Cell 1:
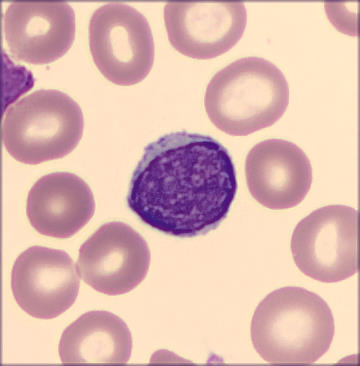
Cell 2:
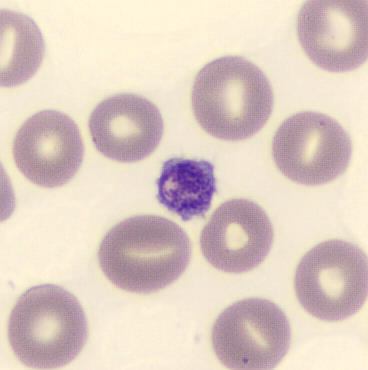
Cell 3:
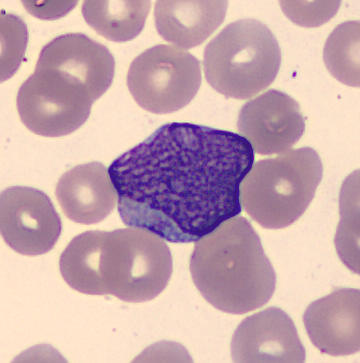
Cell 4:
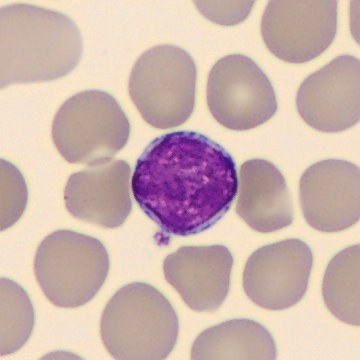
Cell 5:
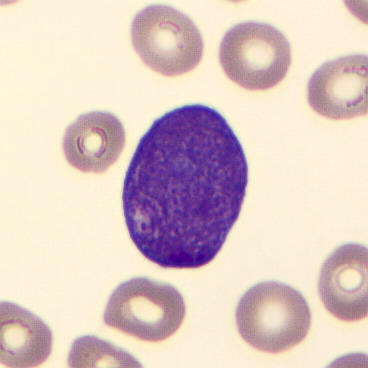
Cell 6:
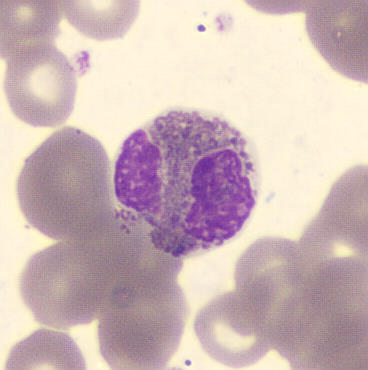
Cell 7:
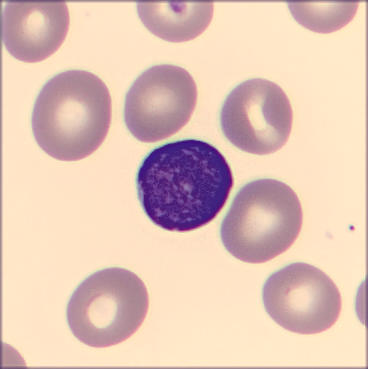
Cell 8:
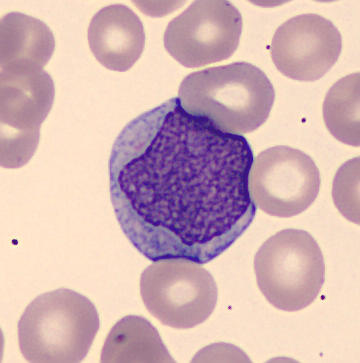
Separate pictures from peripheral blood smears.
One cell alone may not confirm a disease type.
Cell 1: chronic lymphocytic leukemia cell
Cell 2: giant platelet
Cell 3: myeloblast
Cell 4: chronic lymphocytic leukemia cell
Cell 5: acute promyelocytic leukemia (AML-M3) cell
Cell 6: eosinophil
Cell 7: lymphoblast
Cell 8: myeloblast